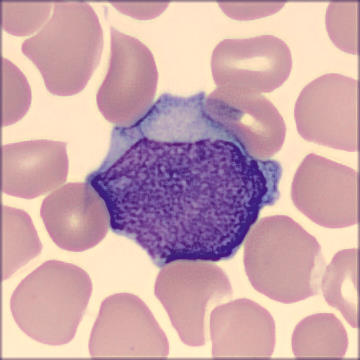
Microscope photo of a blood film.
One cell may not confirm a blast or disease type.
Cell type: myeloblast.